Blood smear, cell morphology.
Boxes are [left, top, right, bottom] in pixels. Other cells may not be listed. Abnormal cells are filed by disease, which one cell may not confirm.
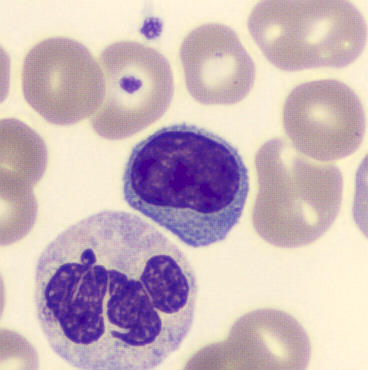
[32, 208, 201, 370]: neutrophil
[121, 121, 252, 250]: lymphocyte